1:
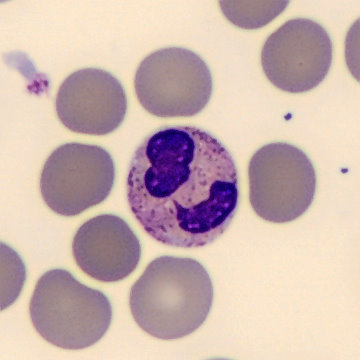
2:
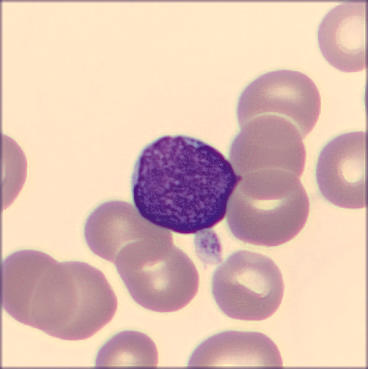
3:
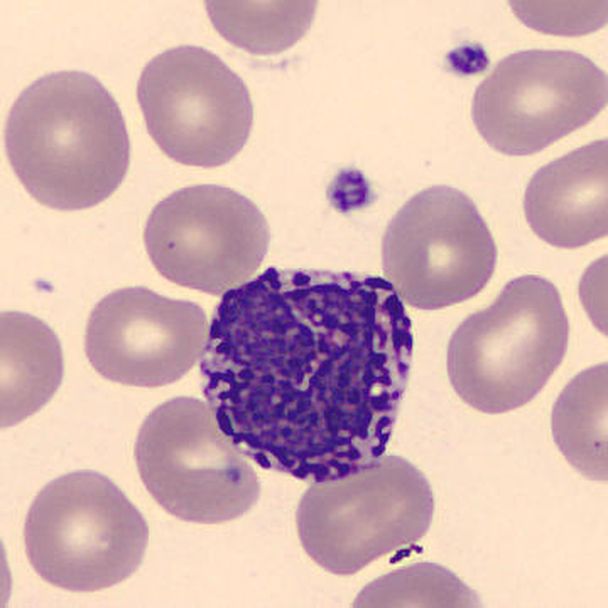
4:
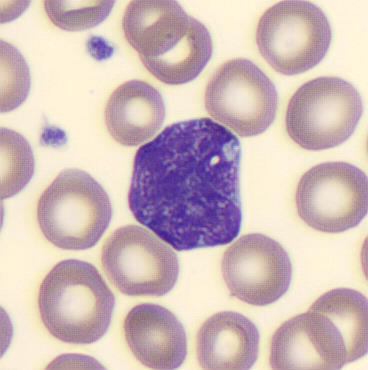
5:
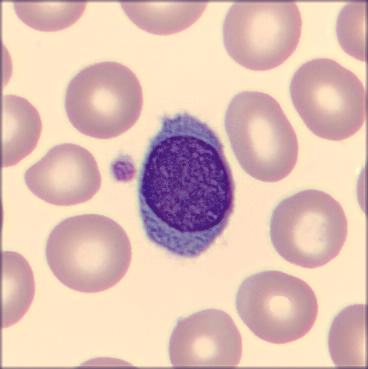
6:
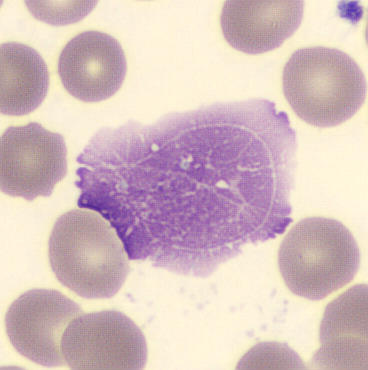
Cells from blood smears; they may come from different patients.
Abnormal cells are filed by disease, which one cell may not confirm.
1: neutrophil
2: lymphoblast
3: basophil
4: lymphoblast
5: lymphocyte
6: lysed cell